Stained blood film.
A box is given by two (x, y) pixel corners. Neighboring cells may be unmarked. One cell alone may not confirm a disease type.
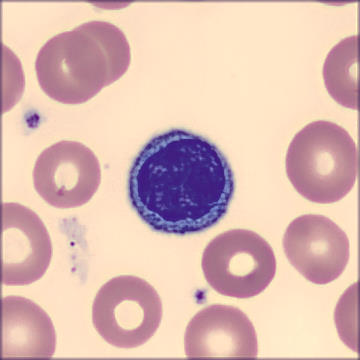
Chronic lymphocytic leukemia cell: (126, 125)-(237, 237)